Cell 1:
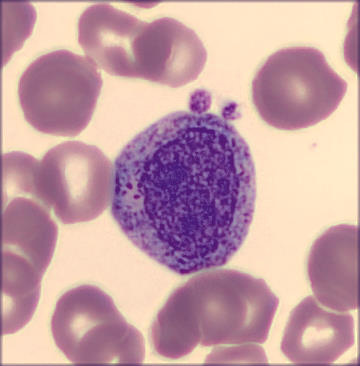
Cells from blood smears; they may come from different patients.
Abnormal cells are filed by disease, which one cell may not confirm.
Myelocyte.
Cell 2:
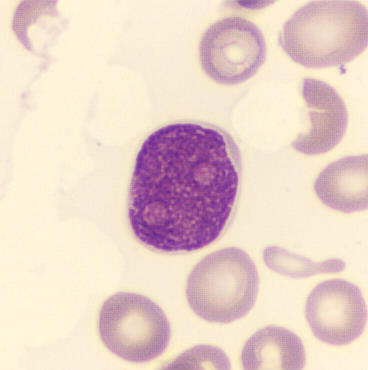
Lymphoblast.
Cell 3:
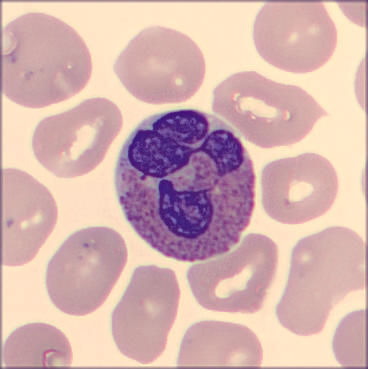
Eosinophil.
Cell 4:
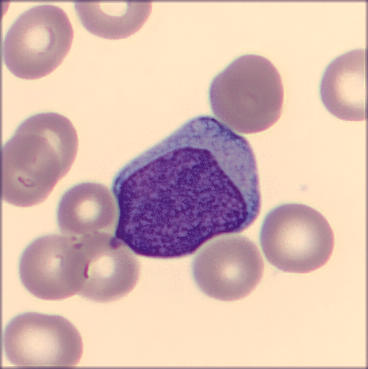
Myeloblast.